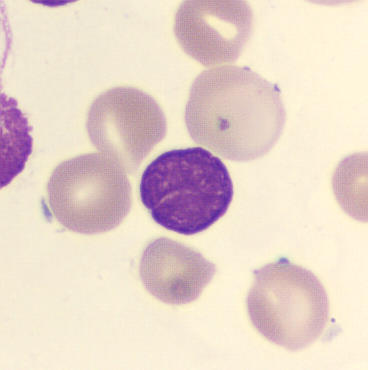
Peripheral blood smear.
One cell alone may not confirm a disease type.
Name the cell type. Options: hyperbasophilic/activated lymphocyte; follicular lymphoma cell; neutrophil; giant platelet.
The cell is a follicular lymphoma cell.